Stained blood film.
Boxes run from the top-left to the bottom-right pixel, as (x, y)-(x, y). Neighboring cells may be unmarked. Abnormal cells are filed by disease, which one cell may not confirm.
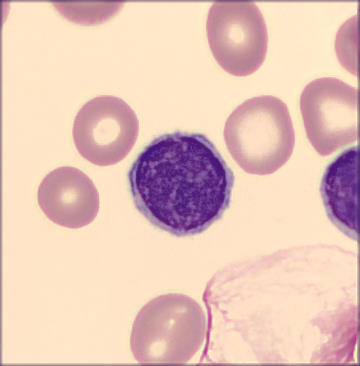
Chronic lymphocytic leukemia cell: (126, 127)-(234, 238)
Chronic lymphocytic leukemia cell: (319, 140)-(358, 245)